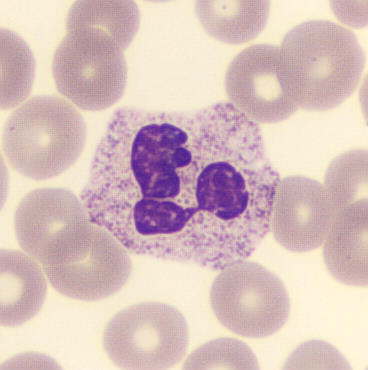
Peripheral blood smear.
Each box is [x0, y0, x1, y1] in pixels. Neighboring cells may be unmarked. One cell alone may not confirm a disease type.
Neutrophil: [80, 99, 279, 272]